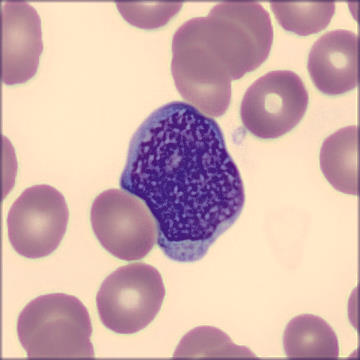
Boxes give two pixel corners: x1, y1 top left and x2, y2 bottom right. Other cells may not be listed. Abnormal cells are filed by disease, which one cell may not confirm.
Peripheral blood smear.
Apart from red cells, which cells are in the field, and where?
Acute promyelocytic leukemia (AML-M3) cell: x1=120 y1=100 x2=248 y2=261